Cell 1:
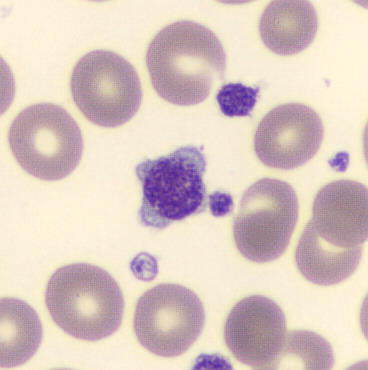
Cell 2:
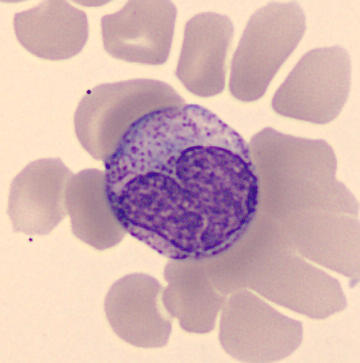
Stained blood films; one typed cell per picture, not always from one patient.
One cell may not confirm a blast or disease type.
Cell 1: giant platelet
Cell 2: metamyelocyte